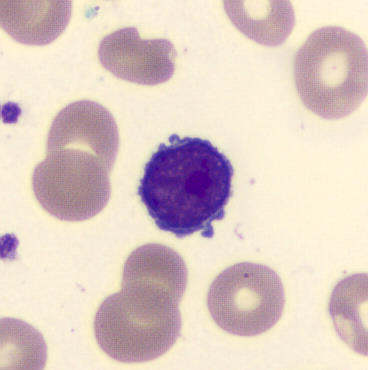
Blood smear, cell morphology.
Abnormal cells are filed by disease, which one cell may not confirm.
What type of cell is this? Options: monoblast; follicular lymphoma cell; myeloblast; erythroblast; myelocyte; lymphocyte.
This is a lymphocyte.